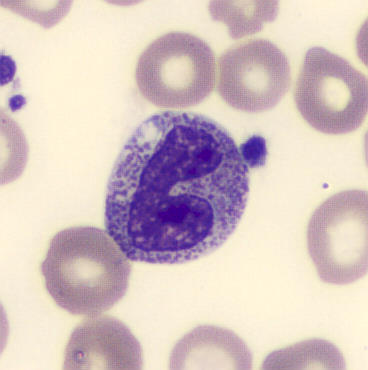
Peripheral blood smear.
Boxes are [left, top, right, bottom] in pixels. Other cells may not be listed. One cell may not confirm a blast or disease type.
[99, 108, 254, 268]: metamyelocyte